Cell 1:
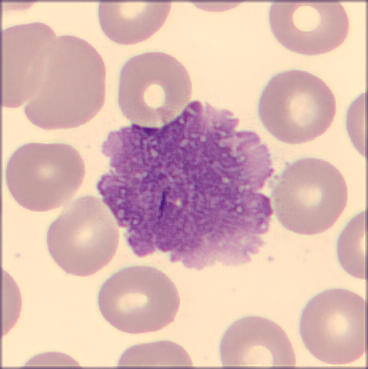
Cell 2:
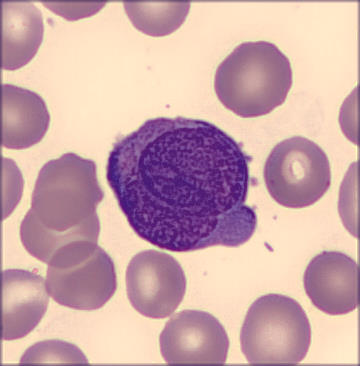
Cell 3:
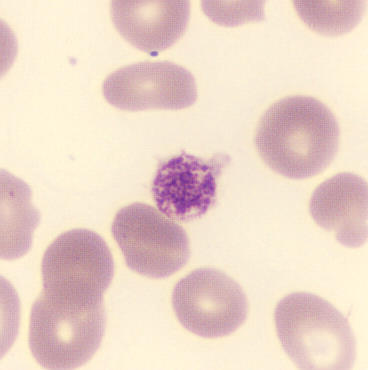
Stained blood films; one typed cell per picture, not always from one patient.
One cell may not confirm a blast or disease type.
Cell 1: lysed cell
Cell 2: acute promyelocytic leukemia (AML-M3) cell
Cell 3: giant platelet